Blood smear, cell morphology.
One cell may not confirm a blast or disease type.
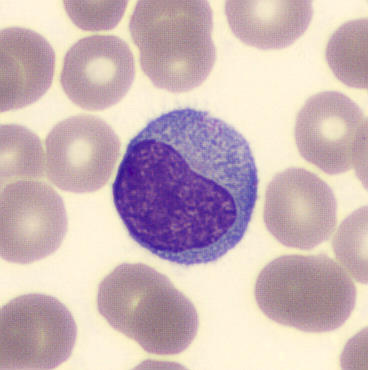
Hyperbasophilic/activated lymphocyte.